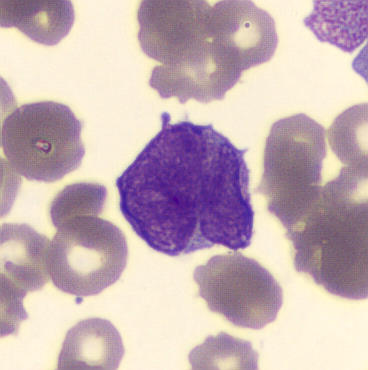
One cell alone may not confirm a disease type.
Stained blood film.
This is an acute promyelocytic leukemia (AML-M3) cell.